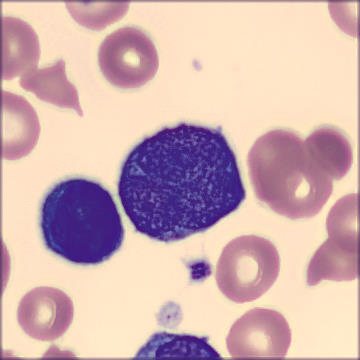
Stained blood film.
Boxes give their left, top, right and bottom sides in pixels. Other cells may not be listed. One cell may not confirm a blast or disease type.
left=116, top=119, right=247, bottom=244: acute promyelocytic leukemia (AML-M3) cell